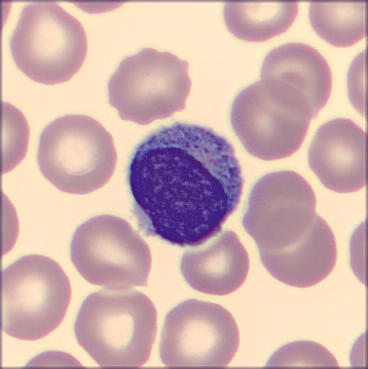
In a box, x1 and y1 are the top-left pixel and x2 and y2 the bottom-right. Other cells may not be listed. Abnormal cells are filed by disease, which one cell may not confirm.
Peripheral blood smear.
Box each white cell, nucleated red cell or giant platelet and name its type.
Lymphocyte: x1=125 y1=121 x2=244 y2=247